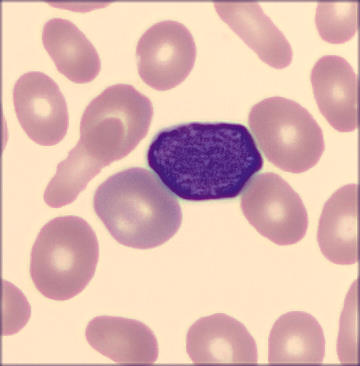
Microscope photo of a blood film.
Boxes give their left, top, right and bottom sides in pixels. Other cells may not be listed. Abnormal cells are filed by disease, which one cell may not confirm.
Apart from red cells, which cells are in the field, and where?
Lymphoblast: left=147, top=117, right=261, bottom=202